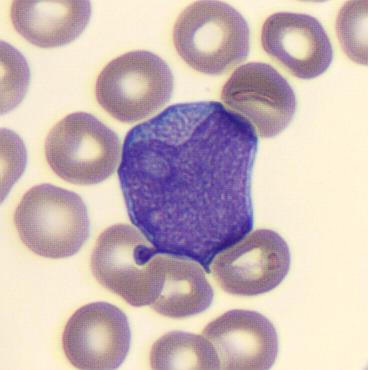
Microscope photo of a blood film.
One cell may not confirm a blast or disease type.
The cell is a myeloblast.